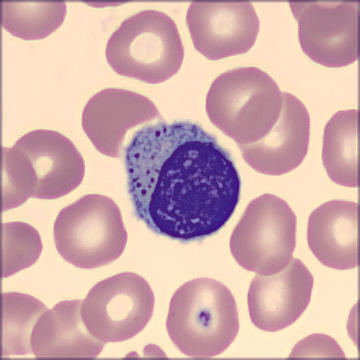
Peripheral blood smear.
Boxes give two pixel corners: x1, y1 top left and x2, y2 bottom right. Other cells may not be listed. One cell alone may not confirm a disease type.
Large granular lymphocyte: x1=123 y1=118 x2=241 y2=243